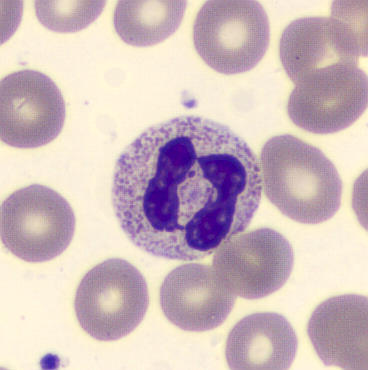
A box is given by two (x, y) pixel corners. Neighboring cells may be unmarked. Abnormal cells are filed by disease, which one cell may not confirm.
Peripheral blood smear.
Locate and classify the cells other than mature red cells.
Neutrophil: (109, 114)-(264, 263)